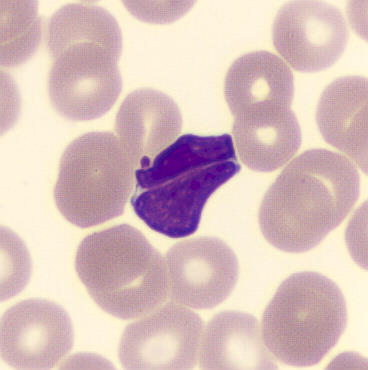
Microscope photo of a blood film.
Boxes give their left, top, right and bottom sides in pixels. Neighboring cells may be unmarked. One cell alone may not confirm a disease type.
Follicular lymphoma cell: left=132, top=131, right=242, bottom=238